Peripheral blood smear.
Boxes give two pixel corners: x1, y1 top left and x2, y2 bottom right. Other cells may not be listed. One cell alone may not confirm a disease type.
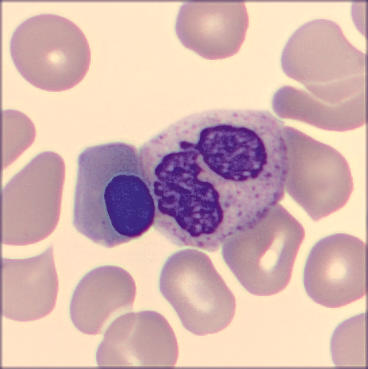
x1=64 y1=125 x2=146 y2=248: erythroblast
x1=140 y1=104 x2=288 y2=251: neutrophil